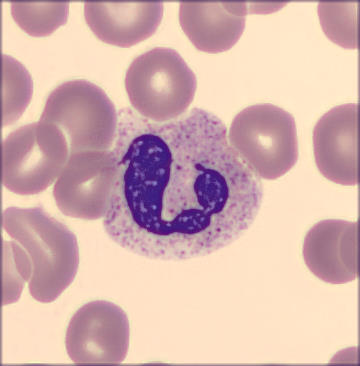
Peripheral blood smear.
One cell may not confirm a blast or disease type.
Neutrophil.